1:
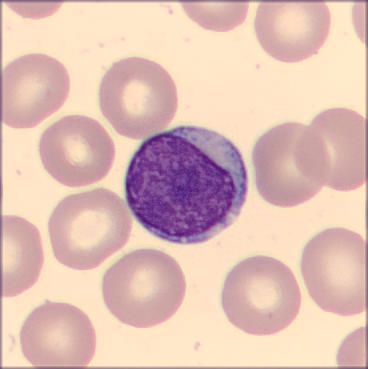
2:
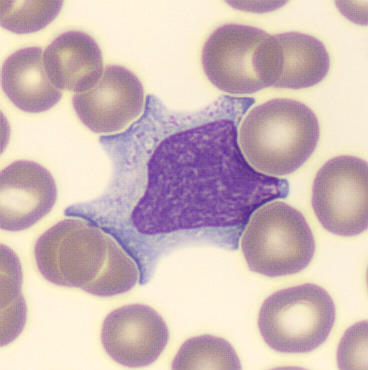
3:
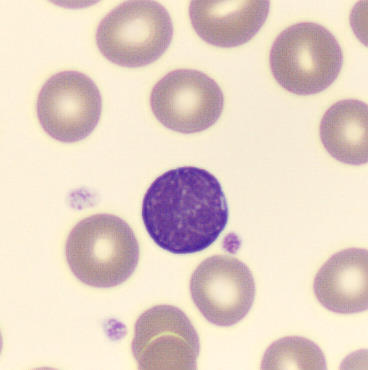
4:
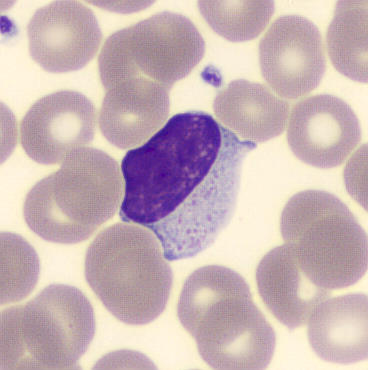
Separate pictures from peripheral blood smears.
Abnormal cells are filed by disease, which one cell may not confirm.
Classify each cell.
1: lymphocyte
2: hyperbasophilic/activated lymphocyte
3: follicular lymphoma cell
4: large granular lymphocyte